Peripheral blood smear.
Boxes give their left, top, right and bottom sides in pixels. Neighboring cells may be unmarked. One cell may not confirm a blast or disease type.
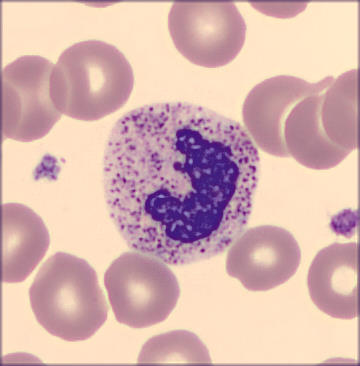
left=100, top=97, right=259, bottom=267: neutrophil